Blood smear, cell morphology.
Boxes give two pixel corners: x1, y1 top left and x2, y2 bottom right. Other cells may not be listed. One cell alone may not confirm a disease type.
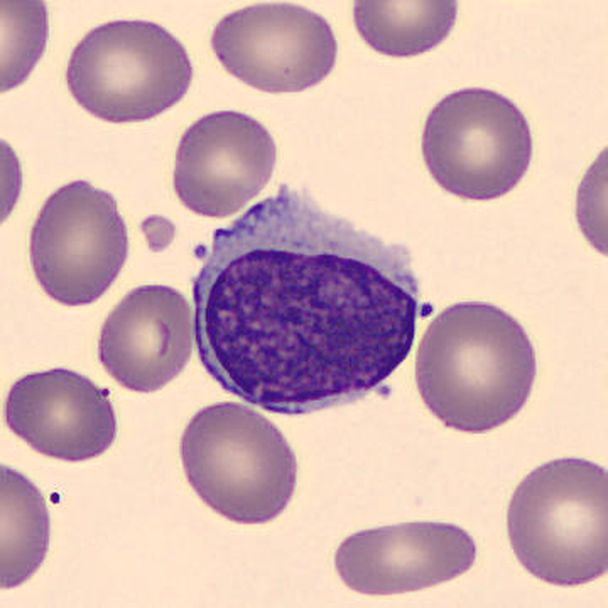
Marginal zone lymphoma cell: x1=190 y1=185 x2=421 y2=418